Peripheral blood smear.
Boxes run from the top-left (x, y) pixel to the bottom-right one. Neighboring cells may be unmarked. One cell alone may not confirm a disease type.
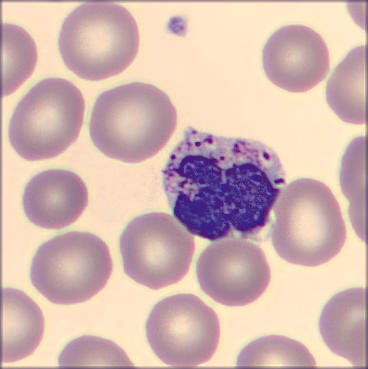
Basophil: (161, 127) to (285, 242)